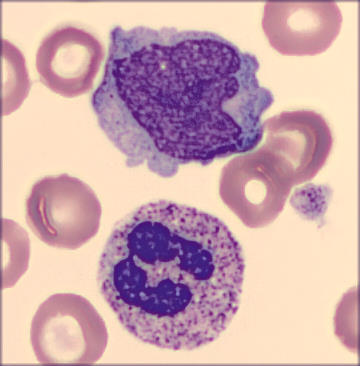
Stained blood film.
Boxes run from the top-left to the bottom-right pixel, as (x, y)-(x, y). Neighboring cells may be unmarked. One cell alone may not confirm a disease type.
(90, 24)-(269, 176): monocyte